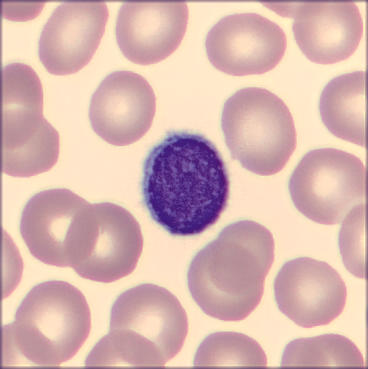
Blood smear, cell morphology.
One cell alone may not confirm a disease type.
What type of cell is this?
This is a lymphocyte.